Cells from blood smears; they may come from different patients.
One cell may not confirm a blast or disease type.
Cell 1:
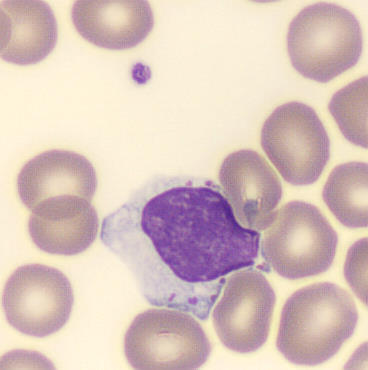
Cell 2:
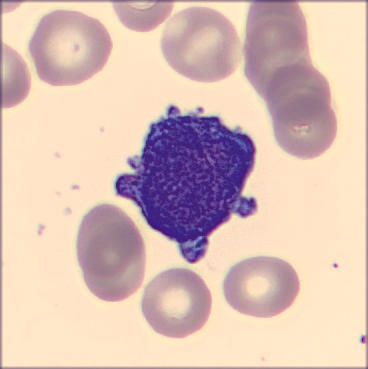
Cell 1: large granular lymphocyte
Cell 2: acute promyelocytic leukemia (AML-M3) cell